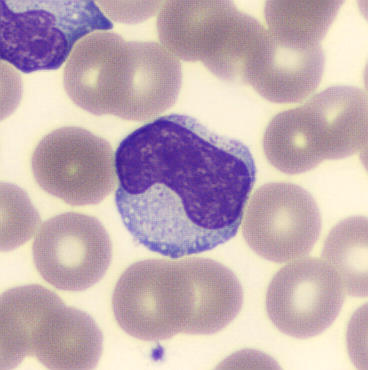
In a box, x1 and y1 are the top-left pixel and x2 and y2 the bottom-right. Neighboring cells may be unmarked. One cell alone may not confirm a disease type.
Peripheral blood smear.
Hyperbasophilic/activated lymphocyte: x1=112 y1=112 x2=257 y2=260